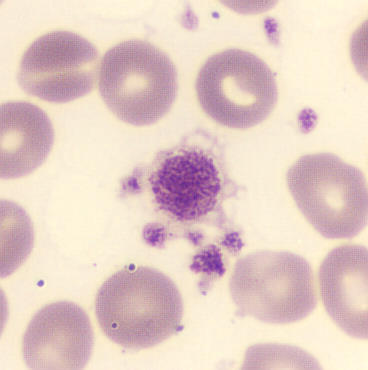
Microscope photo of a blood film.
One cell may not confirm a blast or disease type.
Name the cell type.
Giant platelet.